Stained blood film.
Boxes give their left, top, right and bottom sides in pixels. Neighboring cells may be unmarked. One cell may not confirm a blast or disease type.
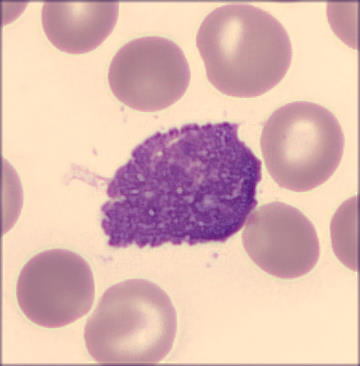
Lysed cell: left=99, top=119, right=262, bottom=250